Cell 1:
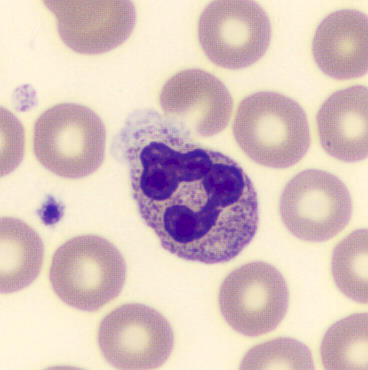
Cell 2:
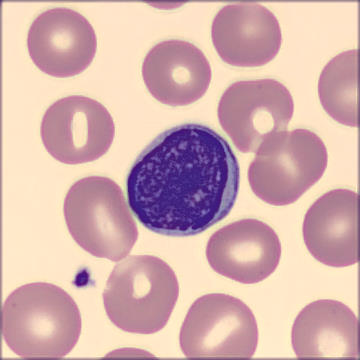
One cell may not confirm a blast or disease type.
Cells from blood smears; they may come from different patients.
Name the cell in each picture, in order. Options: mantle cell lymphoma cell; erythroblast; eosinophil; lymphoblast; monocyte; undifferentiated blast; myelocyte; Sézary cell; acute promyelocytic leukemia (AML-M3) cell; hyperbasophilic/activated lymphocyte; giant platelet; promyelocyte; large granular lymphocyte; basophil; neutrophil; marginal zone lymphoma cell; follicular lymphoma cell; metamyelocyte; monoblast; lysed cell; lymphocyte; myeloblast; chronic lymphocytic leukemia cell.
Cell 1: neutrophil
Cell 2: chronic lymphocytic leukemia cell